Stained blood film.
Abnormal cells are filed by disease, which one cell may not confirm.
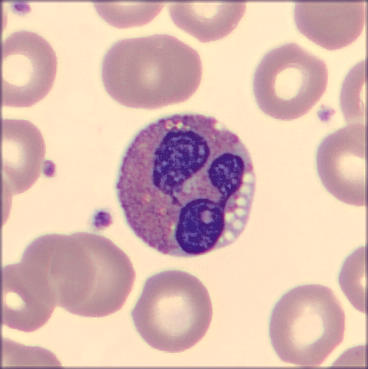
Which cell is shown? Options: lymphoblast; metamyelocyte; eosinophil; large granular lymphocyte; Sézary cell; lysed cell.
The cell is an eosinophil.